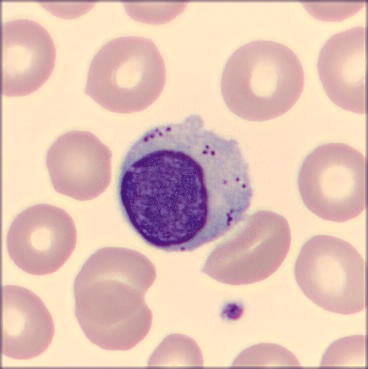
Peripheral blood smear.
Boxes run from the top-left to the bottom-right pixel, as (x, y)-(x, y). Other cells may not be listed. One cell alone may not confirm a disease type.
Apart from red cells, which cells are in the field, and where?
Large granular lymphocyte: (114, 118)-(251, 253)